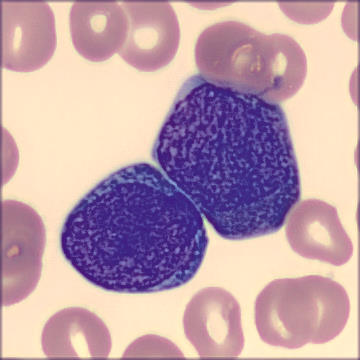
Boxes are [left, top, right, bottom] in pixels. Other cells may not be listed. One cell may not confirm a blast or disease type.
Peripheral blood smear.
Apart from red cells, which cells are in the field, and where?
Myeloblast: [59, 157, 211, 295]
Myeloblast: [151, 72, 303, 240]